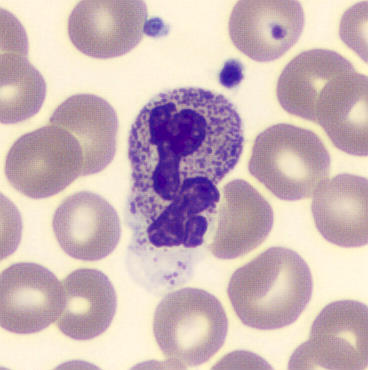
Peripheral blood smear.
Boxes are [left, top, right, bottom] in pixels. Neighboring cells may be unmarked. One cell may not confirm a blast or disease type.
Neutrophil: [124, 82, 244, 292]